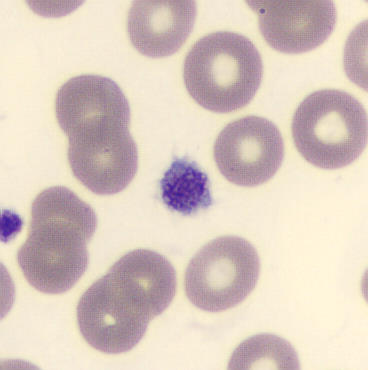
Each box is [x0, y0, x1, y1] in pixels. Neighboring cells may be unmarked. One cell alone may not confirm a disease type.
Peripheral blood smear.
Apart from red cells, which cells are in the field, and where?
Giant platelet: [155, 155, 213, 217]